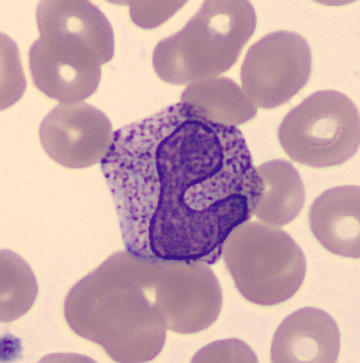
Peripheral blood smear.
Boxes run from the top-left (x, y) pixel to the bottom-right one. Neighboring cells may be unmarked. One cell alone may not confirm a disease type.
(99, 101) to (262, 267): metamyelocyte